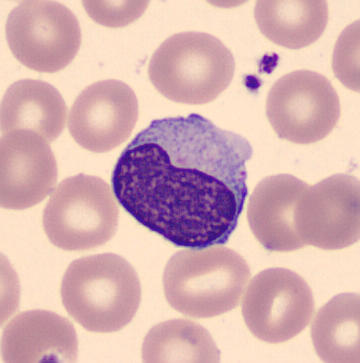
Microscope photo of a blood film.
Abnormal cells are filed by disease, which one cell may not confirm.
This is a hyperbasophilic/activated lymphocyte.